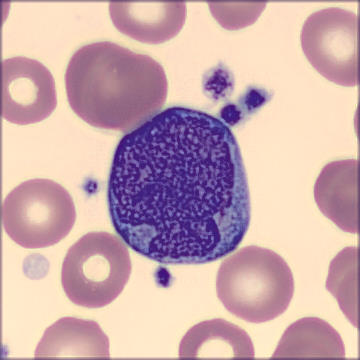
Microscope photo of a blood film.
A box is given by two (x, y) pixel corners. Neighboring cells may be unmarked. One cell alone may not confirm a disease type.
Myeloblast: (103, 105)-(252, 265)